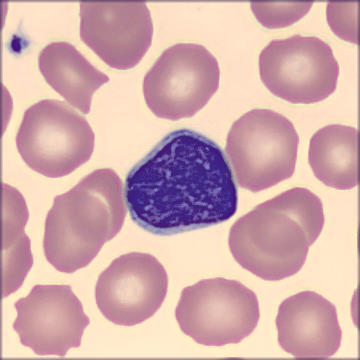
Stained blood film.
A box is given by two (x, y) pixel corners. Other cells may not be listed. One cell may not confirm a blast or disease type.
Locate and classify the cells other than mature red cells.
Chronic lymphocytic leukemia cell: (124, 127)-(237, 236)